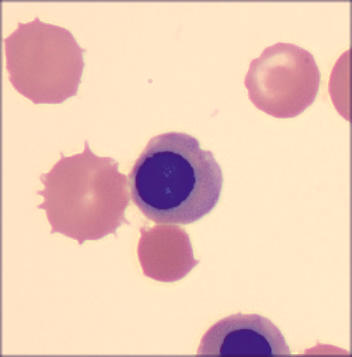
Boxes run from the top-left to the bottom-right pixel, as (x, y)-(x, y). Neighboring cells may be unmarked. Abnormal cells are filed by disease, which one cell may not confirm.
Peripheral blood smear.
(129, 131)-(220, 225): erythroblast
(193, 311)-(292, 357): erythroblast